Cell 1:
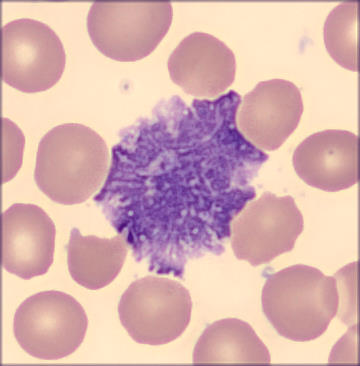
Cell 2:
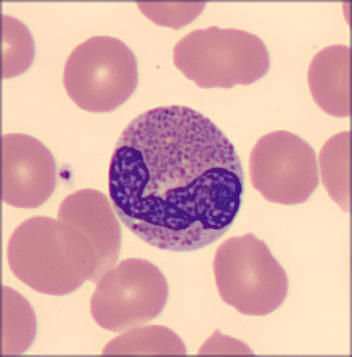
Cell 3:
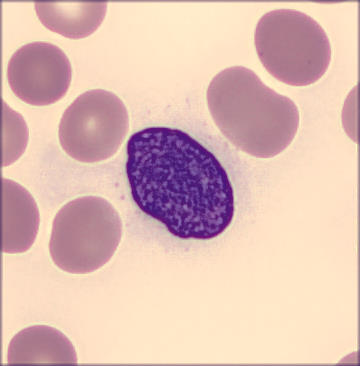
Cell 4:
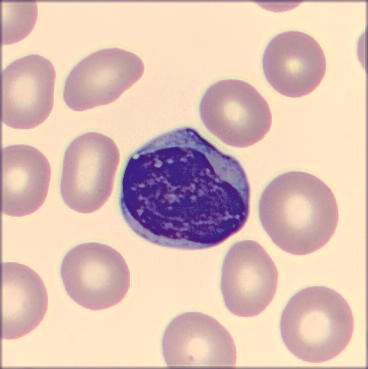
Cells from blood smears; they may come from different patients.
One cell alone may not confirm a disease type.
Cell 1: lysed cell
Cell 2: eosinophil
Cell 3: lysed cell
Cell 4: chronic lymphocytic leukemia cell